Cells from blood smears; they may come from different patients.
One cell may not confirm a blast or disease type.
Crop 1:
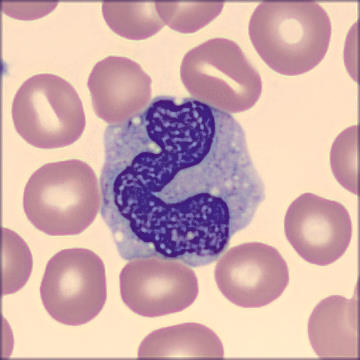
Monocyte.
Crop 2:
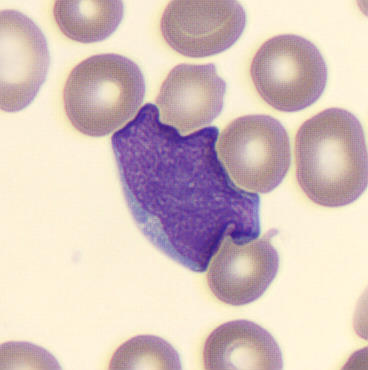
Myeloblast.
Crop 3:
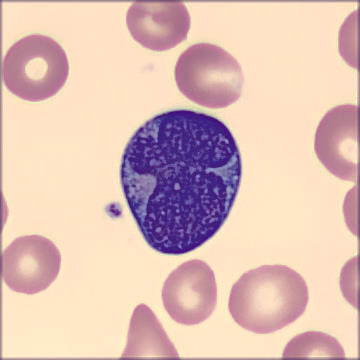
Acute promyelocytic leukemia (AML-M3) cell.